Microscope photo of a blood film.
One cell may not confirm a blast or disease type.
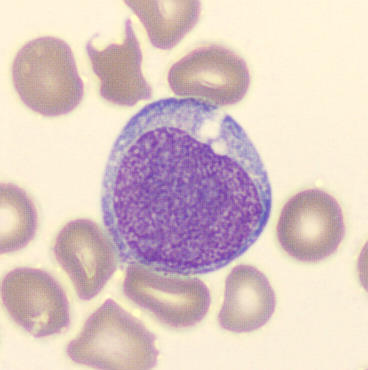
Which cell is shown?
This is a monoblast.